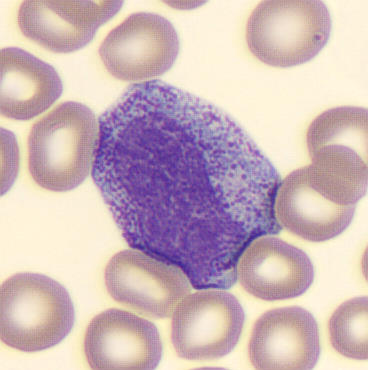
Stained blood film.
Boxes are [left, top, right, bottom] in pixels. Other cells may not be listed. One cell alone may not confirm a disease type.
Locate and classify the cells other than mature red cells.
Promyelocyte: [86, 65, 284, 290]